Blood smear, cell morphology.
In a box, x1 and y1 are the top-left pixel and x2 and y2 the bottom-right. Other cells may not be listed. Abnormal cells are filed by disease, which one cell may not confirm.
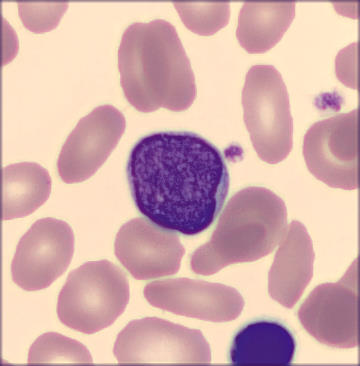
x1=125 y1=127 x2=228 y2=235: lymphoblast